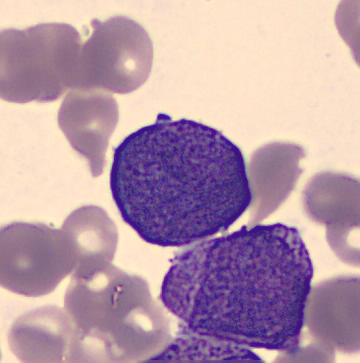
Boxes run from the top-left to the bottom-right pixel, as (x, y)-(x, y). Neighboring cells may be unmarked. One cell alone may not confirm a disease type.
Microscope photo of a blood film.
Acute promyelocytic leukemia (AML-M3) cell: (109, 111)-(249, 249)
Acute promyelocytic leukemia (AML-M3) cell: (160, 223)-(315, 358)